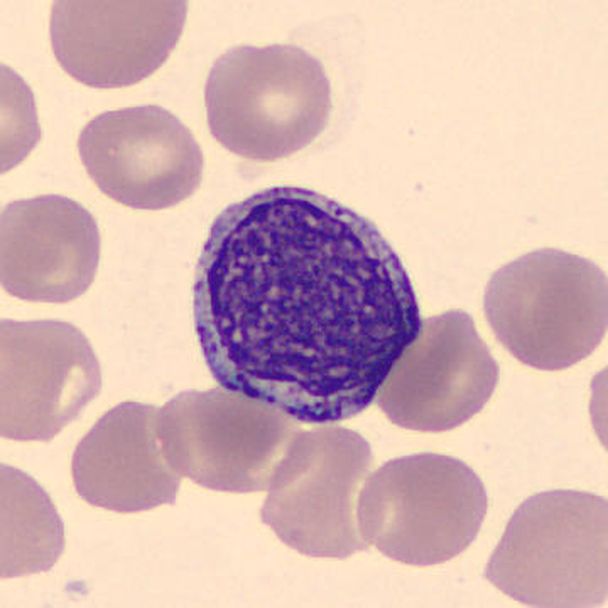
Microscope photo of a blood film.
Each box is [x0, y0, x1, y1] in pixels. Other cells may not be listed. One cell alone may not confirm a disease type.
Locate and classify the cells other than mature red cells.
Myelocyte: [189, 179, 423, 425]